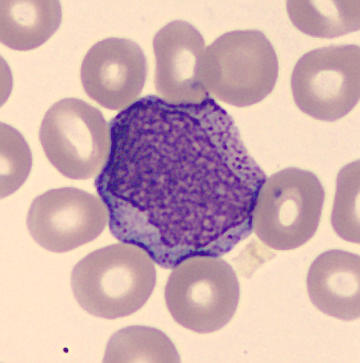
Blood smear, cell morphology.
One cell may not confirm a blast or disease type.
The cell is a promyelocyte.